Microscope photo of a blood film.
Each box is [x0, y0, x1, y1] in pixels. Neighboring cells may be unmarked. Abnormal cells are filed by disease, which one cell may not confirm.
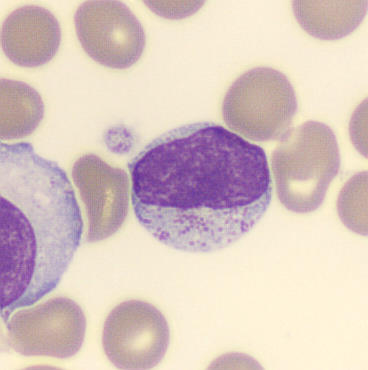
[125, 120, 275, 258]: large granular lymphocyte